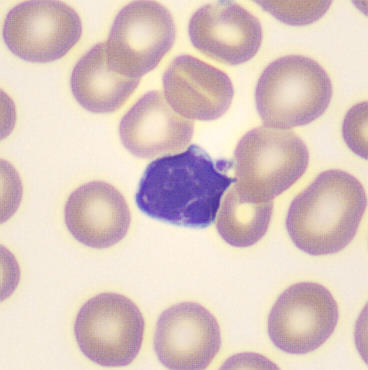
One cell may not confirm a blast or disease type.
Blood smear, cell morphology.
The cell is a chronic lymphocytic leukemia cell.